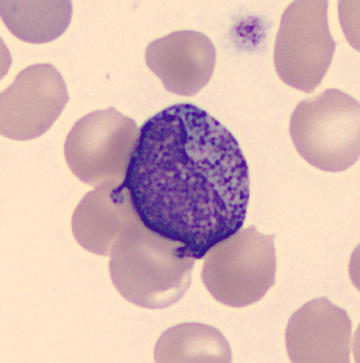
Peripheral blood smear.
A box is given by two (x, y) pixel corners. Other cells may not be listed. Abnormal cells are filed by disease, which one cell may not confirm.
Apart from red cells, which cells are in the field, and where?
Promyelocyte: (122, 102)-(252, 258)